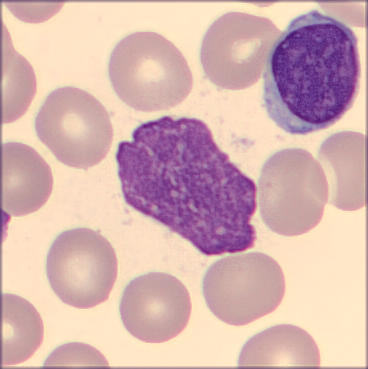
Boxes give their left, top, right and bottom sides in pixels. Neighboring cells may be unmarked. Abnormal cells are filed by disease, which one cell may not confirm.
Stained blood film.
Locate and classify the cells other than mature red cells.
Lysed cell: left=113, top=113, right=258, bottom=259
Marginal zone lymphoma cell: left=260, top=12, right=345, bottom=147